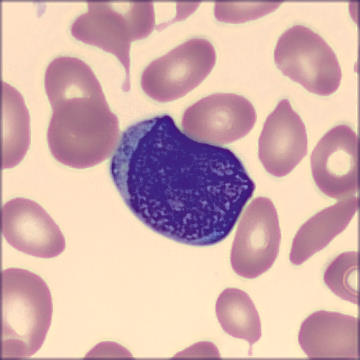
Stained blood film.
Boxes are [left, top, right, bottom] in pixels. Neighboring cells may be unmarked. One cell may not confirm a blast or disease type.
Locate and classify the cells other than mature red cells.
Undifferentiated blast: [108, 114, 254, 249]